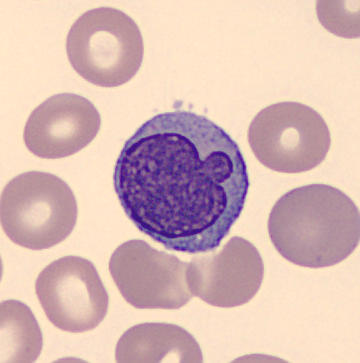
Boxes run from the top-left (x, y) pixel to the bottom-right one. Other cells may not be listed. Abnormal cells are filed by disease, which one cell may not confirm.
Microscope photo of a blood film.
(111, 109) to (251, 255): hyperbasophilic/activated lymphocyte